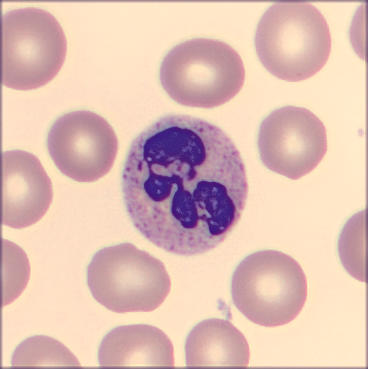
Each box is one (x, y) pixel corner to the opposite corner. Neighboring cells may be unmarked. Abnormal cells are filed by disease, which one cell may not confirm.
Blood smear, cell morphology.
Neutrophil: (119, 113) to (250, 258)